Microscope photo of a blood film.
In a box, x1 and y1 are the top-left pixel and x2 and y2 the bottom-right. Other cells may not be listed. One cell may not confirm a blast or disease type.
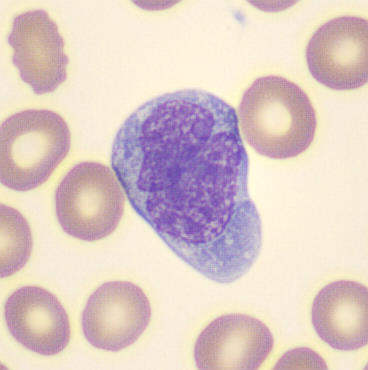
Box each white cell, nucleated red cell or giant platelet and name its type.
Monocyte: x1=106 y1=85 x2=264 y2=288